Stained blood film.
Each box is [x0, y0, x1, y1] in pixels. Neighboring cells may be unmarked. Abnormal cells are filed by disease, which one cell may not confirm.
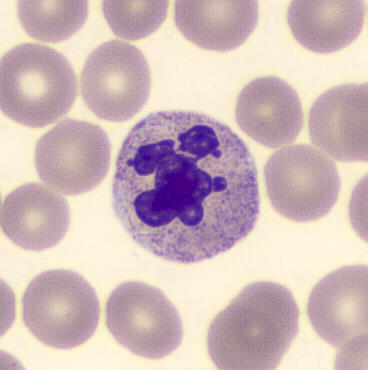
Neutrophil: [110, 107, 261, 266]